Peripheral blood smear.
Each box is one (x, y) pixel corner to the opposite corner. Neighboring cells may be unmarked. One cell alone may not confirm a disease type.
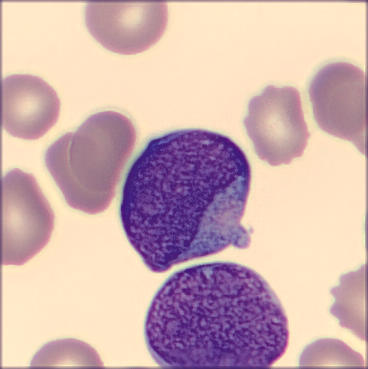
(118, 124) to (253, 274): myeloblast
(125, 283) to (302, 369): myeloblast